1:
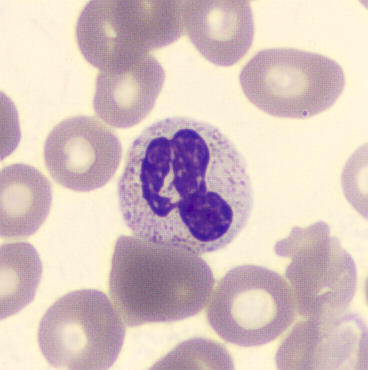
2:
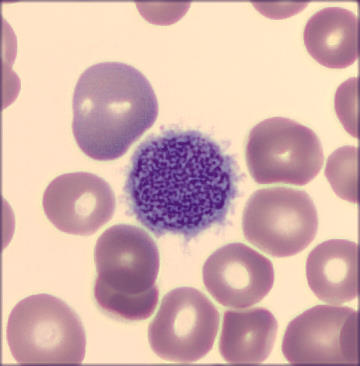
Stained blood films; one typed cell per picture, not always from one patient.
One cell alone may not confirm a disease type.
1: neutrophil
2: giant platelet